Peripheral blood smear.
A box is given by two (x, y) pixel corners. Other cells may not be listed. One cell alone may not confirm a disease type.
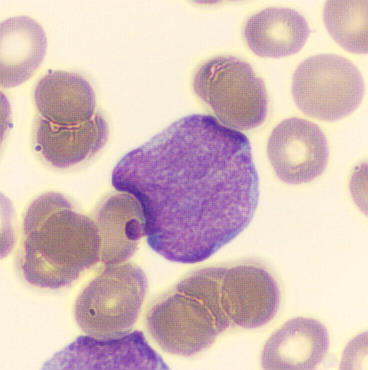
Acute promyelocytic leukemia (AML-M3) cell: (111, 111)-(263, 266)